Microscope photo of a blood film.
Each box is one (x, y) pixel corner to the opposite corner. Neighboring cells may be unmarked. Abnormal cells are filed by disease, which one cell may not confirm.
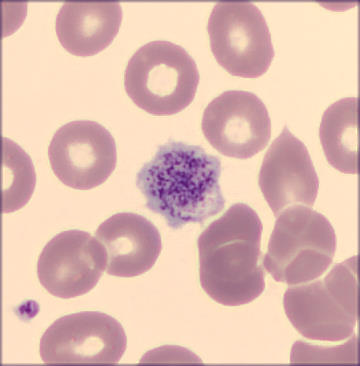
(135, 143) to (227, 227): giant platelet